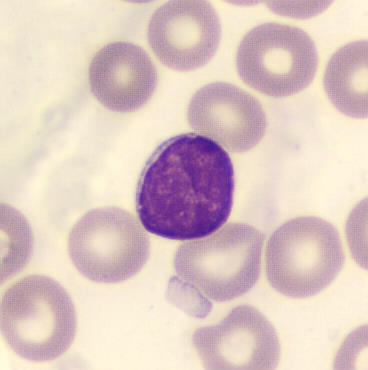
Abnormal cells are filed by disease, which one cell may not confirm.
Stained blood film.
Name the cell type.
Mantle cell lymphoma cell.